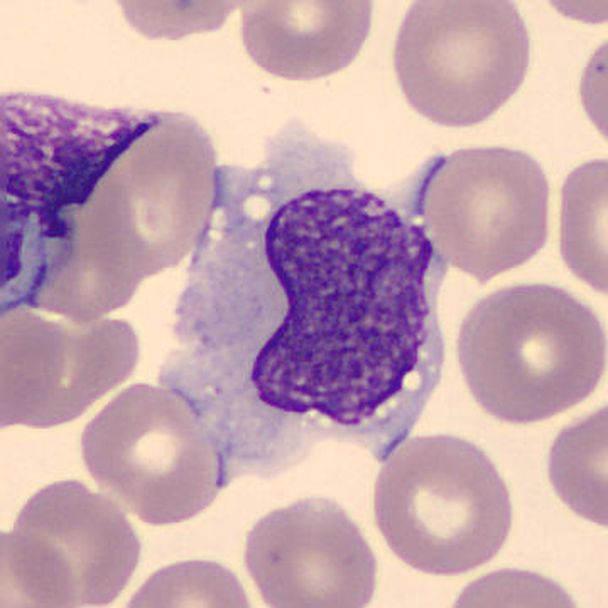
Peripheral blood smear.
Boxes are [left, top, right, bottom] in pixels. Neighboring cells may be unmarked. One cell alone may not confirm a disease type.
Monocyte: [167, 127, 450, 473]